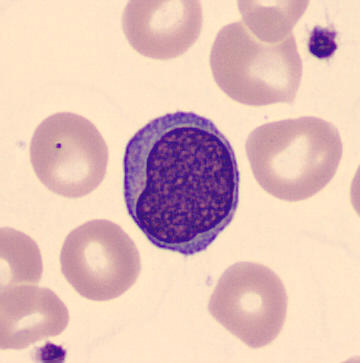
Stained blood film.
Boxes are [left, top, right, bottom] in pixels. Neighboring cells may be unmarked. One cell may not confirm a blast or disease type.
[122, 109, 241, 256]: marginal zone lymphoma cell